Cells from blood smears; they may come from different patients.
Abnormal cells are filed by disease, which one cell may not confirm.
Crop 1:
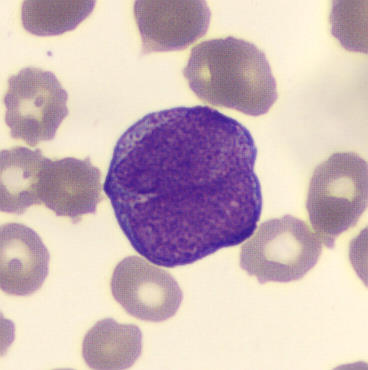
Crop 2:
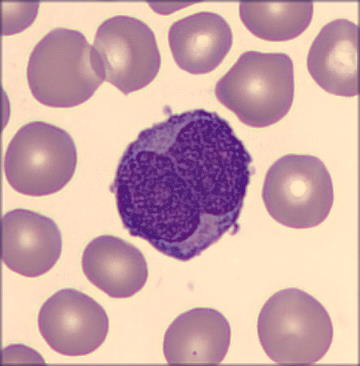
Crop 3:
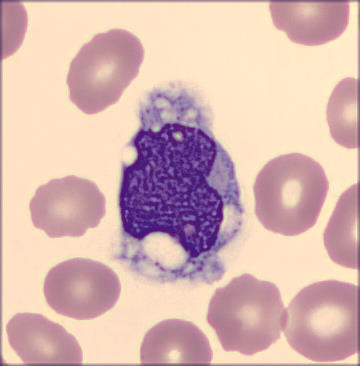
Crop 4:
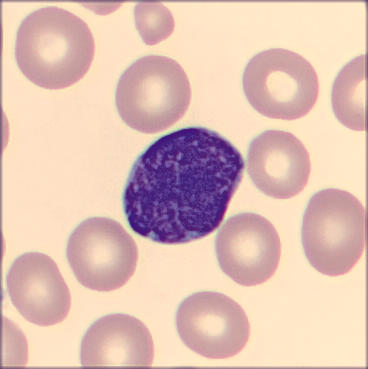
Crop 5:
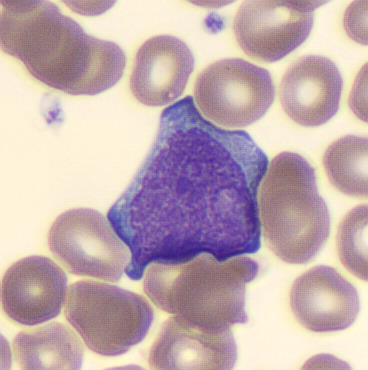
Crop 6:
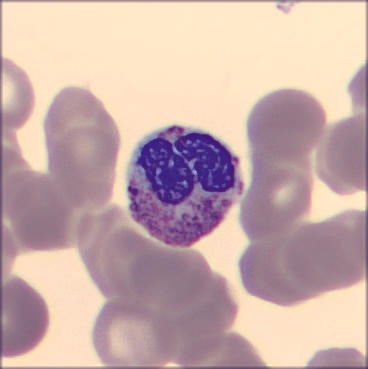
Crop 1: acute promyelocytic leukemia (AML-M3) cell
Crop 2: acute promyelocytic leukemia (AML-M3) cell
Crop 3: monocyte
Crop 4: lymphoblast
Crop 5: undifferentiated blast
Crop 6: eosinophil